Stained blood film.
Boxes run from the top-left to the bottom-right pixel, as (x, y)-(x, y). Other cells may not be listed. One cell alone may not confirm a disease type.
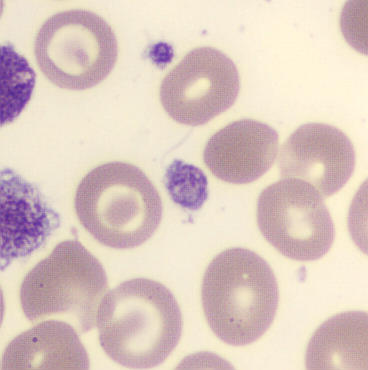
(0, 159)-(64, 267): giant platelet
(153, 138)-(211, 250): giant platelet